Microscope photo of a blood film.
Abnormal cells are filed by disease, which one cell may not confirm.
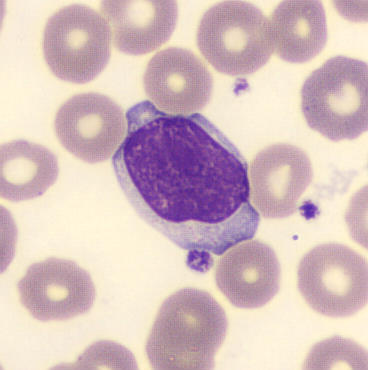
Hyperbasophilic/activated lymphocyte.